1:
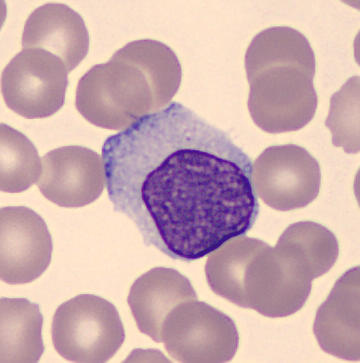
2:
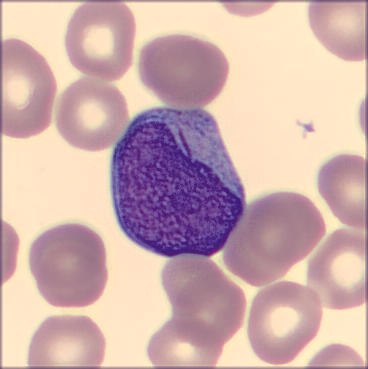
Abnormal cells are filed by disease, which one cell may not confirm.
Stained blood films; one typed cell per picture, not always from one patient.
1: hyperbasophilic/activated lymphocyte
2: myeloblast